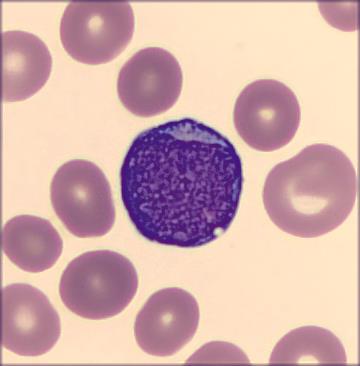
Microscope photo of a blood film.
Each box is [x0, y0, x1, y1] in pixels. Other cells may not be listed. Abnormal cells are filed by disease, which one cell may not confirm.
Lymphoblast: [118, 117, 245, 249]